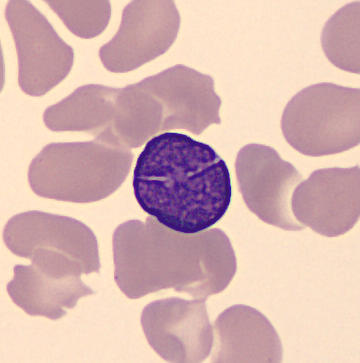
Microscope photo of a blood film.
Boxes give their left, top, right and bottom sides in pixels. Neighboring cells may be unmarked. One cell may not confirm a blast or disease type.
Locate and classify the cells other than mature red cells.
Follicular lymphoma cell: left=131, top=131, right=232, bottom=234